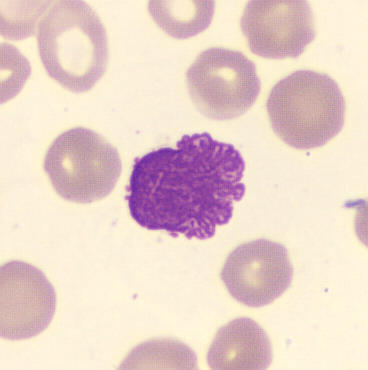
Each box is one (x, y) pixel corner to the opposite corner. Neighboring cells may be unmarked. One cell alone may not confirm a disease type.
Stained blood film.
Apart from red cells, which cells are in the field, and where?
Lysed cell: (125, 129) to (247, 242)